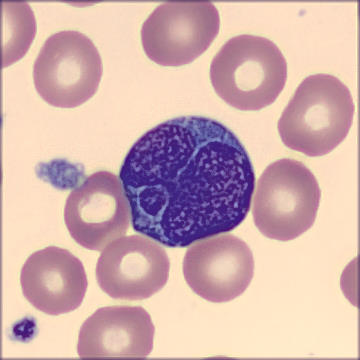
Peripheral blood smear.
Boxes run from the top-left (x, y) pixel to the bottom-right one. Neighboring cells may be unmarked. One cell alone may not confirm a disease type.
Myeloblast: (118, 113) to (257, 251)